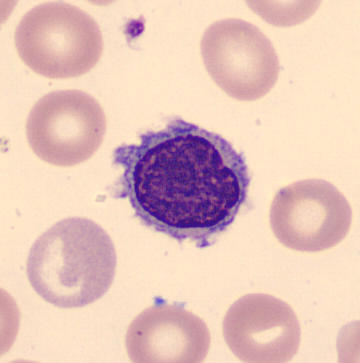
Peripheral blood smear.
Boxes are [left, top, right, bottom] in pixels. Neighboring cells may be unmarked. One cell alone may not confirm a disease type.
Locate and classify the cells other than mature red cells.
Marginal zone lymphoma cell: [112, 115, 251, 246]